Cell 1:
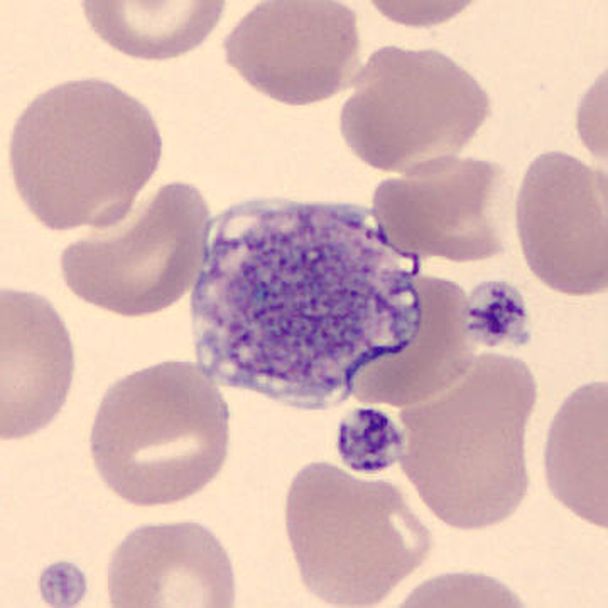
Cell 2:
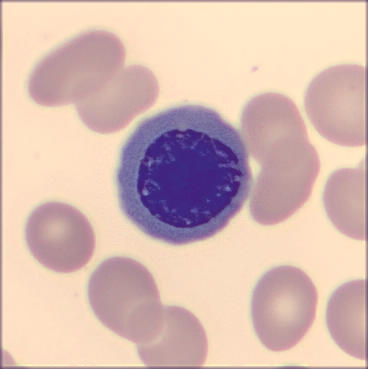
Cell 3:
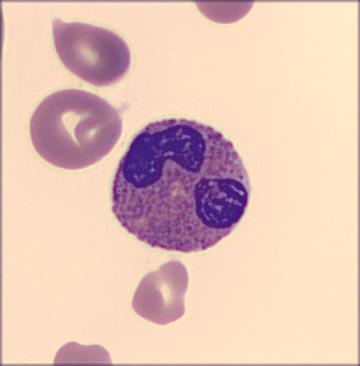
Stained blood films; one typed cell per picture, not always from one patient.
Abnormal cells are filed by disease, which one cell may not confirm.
Cell 1: giant platelet
Cell 2: erythroblast
Cell 3: eosinophil